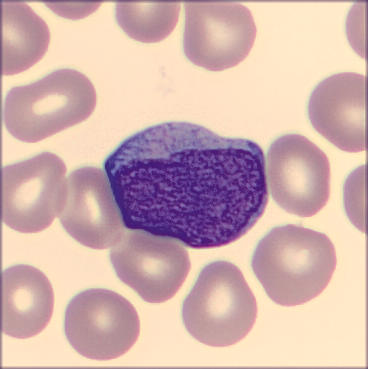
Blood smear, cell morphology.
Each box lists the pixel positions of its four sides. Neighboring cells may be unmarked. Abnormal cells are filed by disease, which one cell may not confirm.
left=102, top=118, right=269, bottom=251: undifferentiated blast